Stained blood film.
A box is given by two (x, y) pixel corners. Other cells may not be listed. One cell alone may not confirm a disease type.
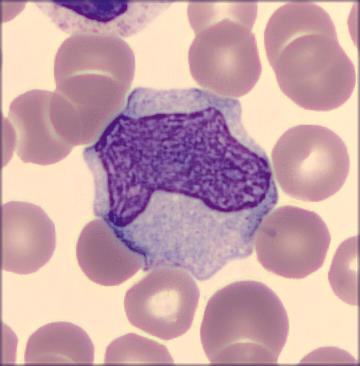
Monocyte: (86, 86)-(274, 283)